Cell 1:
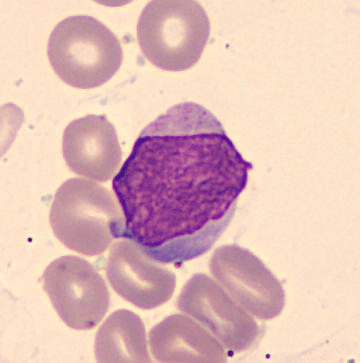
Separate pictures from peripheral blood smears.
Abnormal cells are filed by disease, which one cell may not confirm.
Myeloblast.
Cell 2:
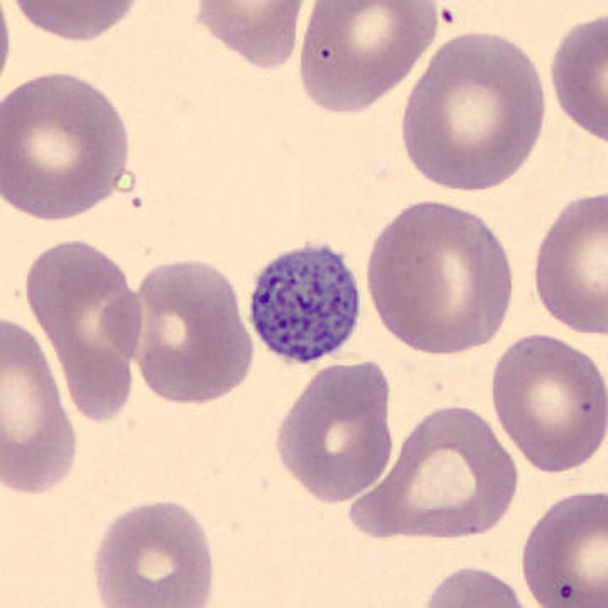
Giant platelet.